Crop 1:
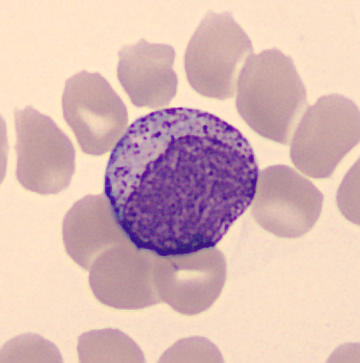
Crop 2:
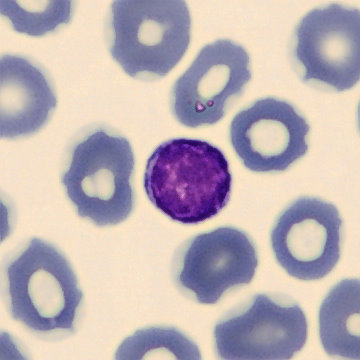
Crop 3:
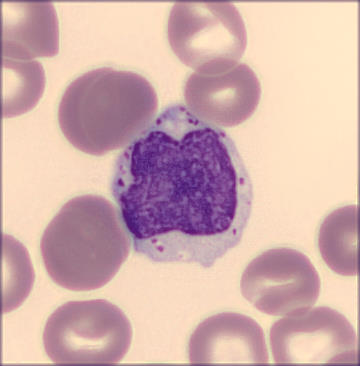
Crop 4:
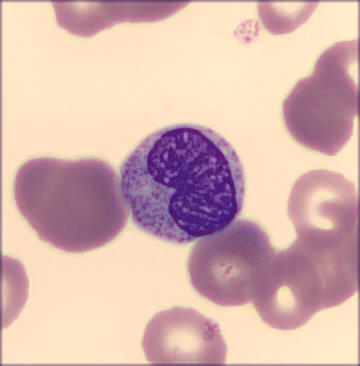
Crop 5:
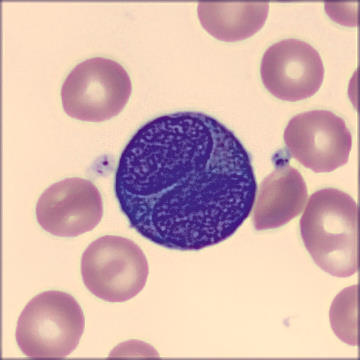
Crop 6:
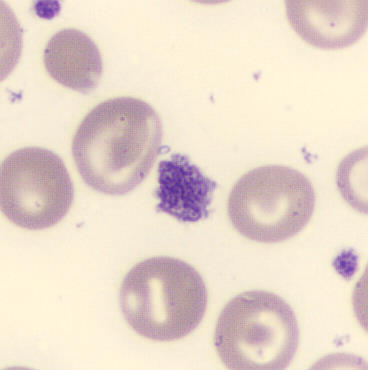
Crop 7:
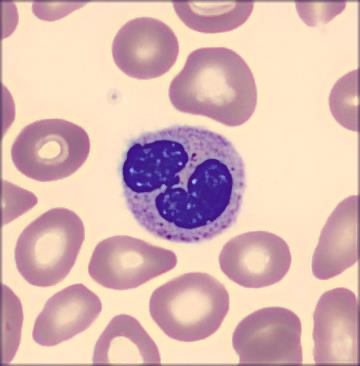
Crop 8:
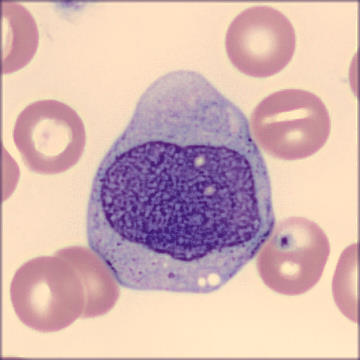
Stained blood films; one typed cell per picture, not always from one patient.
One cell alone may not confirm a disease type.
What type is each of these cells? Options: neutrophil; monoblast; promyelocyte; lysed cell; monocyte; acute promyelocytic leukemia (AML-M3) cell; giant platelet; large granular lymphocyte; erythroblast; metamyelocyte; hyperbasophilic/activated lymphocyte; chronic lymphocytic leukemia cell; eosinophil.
Crop 1: promyelocyte
Crop 2: chronic lymphocytic leukemia cell
Crop 3: large granular lymphocyte
Crop 4: metamyelocyte
Crop 5: acute promyelocytic leukemia (AML-M3) cell
Crop 6: giant platelet
Crop 7: neutrophil
Crop 8: monoblast